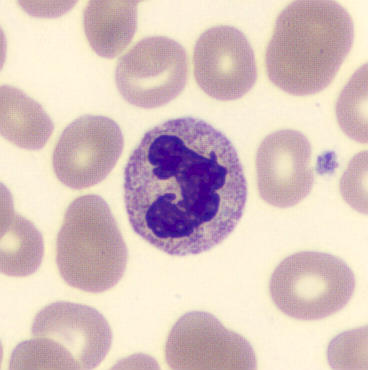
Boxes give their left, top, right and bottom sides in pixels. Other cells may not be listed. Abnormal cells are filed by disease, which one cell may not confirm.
Stained blood film.
Neutrophil: left=121, top=115, right=251, bottom=260